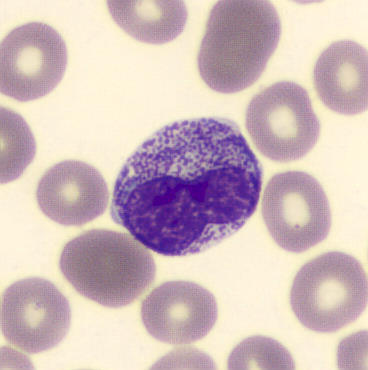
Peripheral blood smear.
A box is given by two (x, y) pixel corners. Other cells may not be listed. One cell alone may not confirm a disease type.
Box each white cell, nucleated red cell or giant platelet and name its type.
Metamyelocyte: (109, 115)-(265, 260)